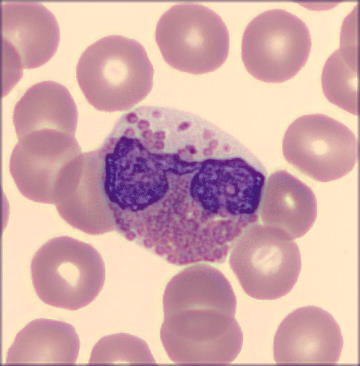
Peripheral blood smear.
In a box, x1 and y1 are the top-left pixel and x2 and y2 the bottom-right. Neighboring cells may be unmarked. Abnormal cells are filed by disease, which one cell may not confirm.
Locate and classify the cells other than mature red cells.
Eosinophil: x1=95 y1=104 x2=267 y2=266